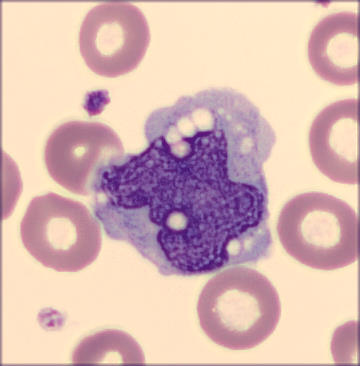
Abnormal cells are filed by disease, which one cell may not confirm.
Microscope photo of a blood film.
Monocyte.